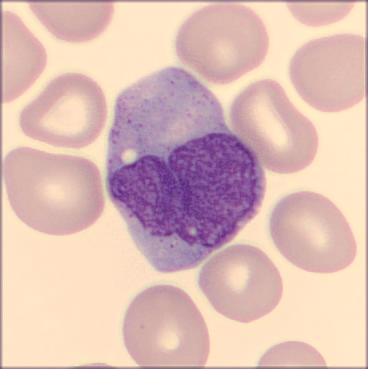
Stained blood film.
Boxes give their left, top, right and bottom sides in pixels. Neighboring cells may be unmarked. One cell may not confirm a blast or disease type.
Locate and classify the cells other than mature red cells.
Monocyte: left=102, top=64, right=265, bottom=275